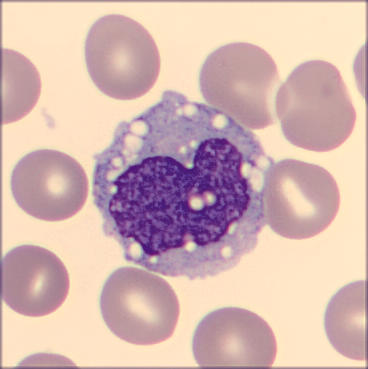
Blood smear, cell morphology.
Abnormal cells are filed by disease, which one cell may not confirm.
Cell type: monocyte.